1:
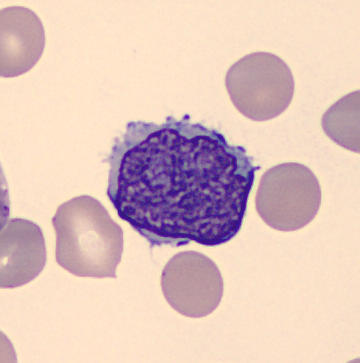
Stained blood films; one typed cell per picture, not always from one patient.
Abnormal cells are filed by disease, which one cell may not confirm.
Mantle cell lymphoma cell.
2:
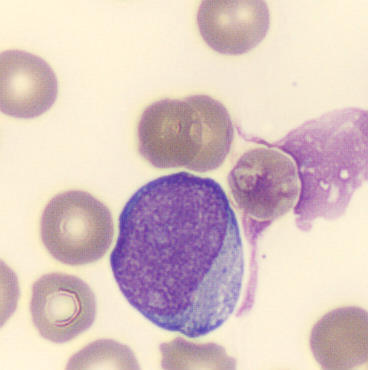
Undifferentiated blast.
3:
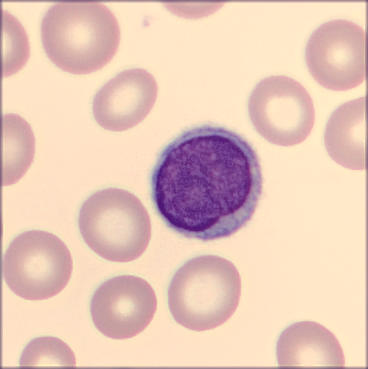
Marginal zone lymphoma cell.
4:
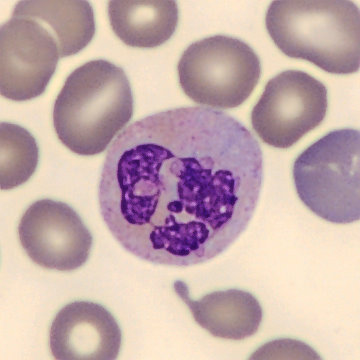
Neutrophil.